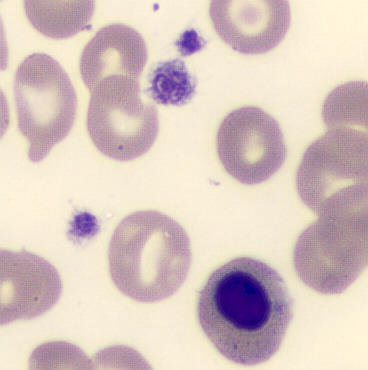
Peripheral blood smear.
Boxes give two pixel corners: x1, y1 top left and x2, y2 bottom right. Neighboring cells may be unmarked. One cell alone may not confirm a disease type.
x1=123 y1=45 x2=220 y2=158: giant platelet